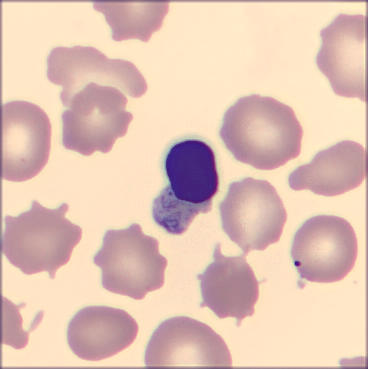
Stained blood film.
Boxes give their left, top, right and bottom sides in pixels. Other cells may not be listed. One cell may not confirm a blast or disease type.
left=151, top=134, right=219, bottom=235: erythroblast